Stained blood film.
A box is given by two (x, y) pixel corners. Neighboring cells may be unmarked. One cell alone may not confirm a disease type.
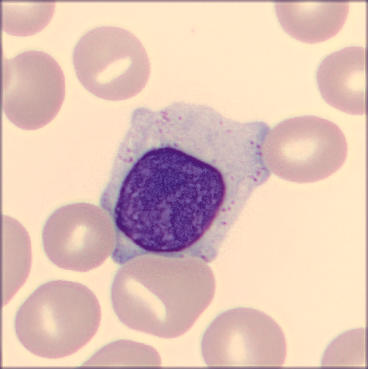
(98, 102)-(262, 274): large granular lymphocyte